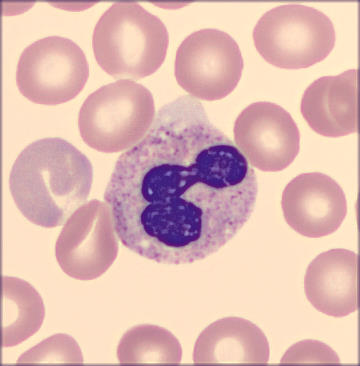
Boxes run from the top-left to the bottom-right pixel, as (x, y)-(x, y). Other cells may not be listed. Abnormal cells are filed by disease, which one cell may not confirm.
Blood smear, cell morphology.
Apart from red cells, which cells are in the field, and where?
Neutrophil: (103, 104)-(257, 267)